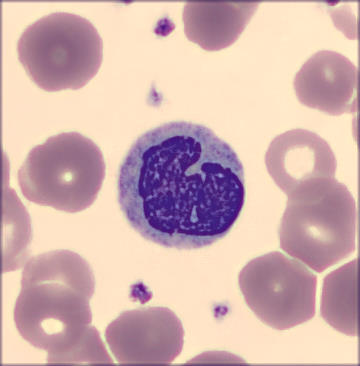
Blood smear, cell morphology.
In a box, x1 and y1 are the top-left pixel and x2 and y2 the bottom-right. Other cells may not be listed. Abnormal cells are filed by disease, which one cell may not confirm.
x1=115 y1=118 x2=248 y2=253: monocyte